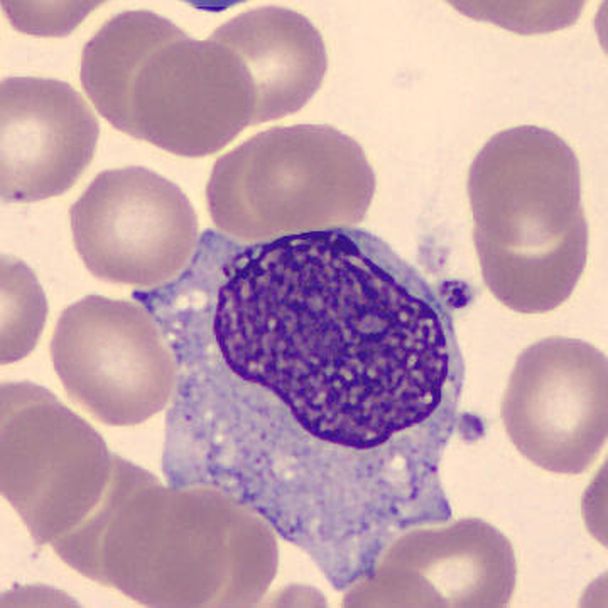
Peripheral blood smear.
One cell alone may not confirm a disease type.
Large granular lymphocyte.